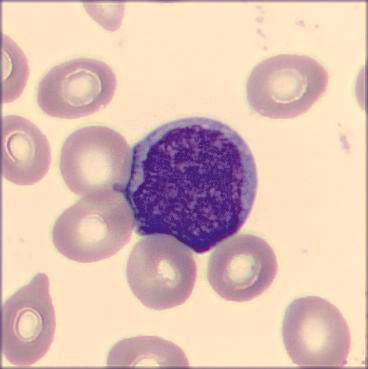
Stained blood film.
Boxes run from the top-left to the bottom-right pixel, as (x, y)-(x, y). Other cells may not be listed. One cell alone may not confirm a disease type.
Undifferentiated blast: (123, 114)-(259, 255)